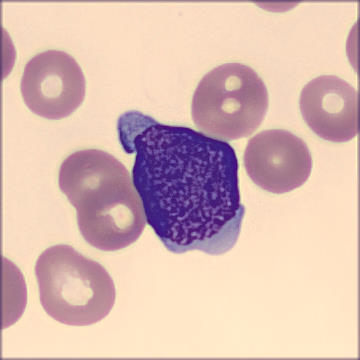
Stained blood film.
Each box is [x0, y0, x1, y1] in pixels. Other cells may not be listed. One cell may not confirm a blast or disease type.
Undifferentiated blast: [124, 113, 245, 256]